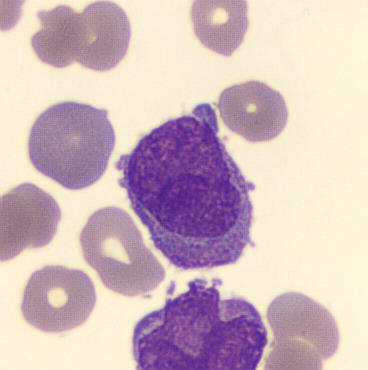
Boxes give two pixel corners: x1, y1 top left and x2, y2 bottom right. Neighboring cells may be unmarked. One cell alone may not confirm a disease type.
Microscope photo of a blood film.
Acute promyelocytic leukemia (AML-M3) cell: x1=117 y1=104 x2=259 y2=271
Acute promyelocytic leukemia (AML-M3) cell: x1=124 y1=282 x2=267 y2=370